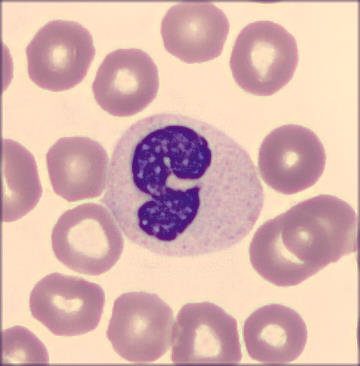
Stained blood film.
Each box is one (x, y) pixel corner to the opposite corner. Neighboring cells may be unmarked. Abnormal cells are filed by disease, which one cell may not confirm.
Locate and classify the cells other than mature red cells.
Neutrophil: (104, 111) to (263, 259)